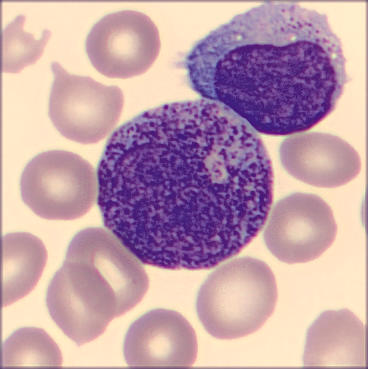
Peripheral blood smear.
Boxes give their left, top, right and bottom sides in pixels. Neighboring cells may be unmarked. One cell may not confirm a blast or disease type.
Promyelocyte: left=92, top=98, right=275, bottom=272
Large granular lymphocyte: left=192, top=2, right=328, bottom=140